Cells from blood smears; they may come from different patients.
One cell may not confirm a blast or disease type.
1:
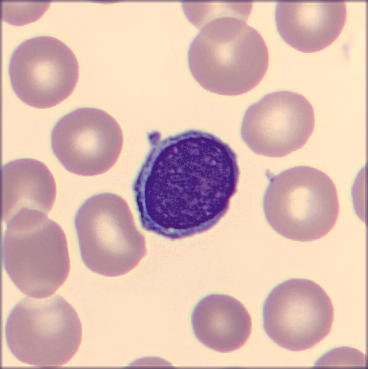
Lymphocyte.
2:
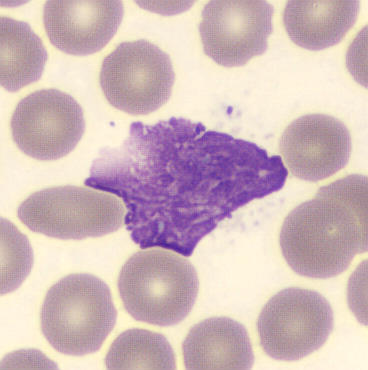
Lysed cell.
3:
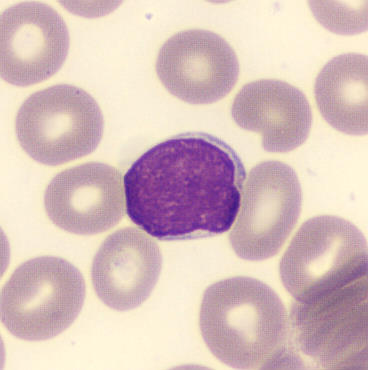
Mantle cell lymphoma cell.
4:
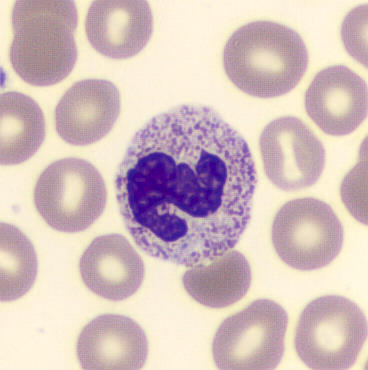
Neutrophil.
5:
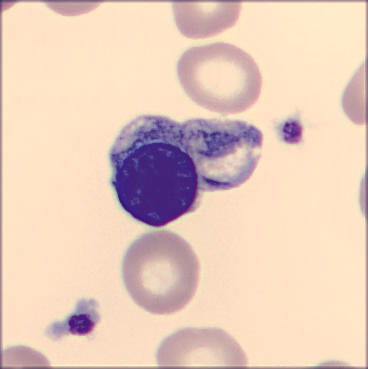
Erythroblast.
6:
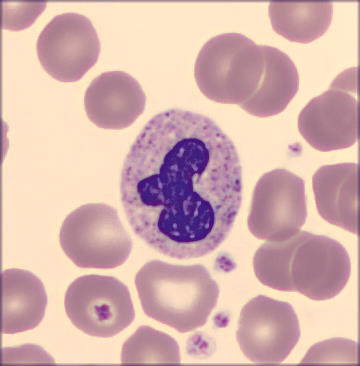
Neutrophil.